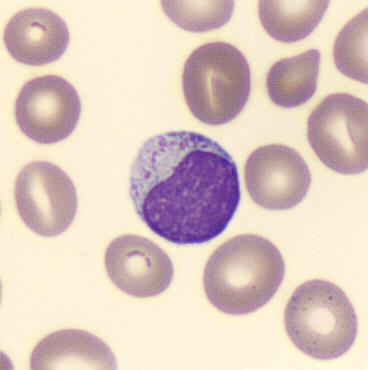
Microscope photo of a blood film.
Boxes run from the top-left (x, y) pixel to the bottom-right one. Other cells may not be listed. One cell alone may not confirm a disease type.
Large granular lymphocyte: (128, 126) to (242, 246)